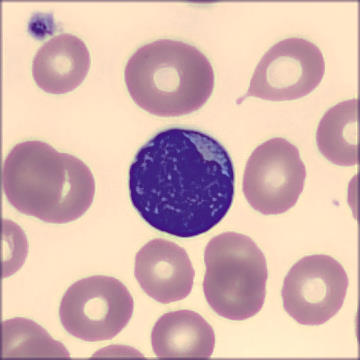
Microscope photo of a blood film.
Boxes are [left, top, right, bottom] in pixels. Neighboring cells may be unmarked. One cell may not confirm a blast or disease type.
[127, 124, 236, 238]: undifferentiated blast